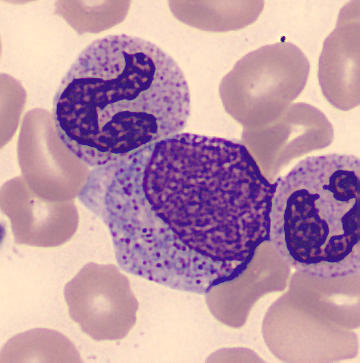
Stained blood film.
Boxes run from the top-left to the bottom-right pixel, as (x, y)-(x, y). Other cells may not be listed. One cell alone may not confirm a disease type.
3 cells are marked: neutrophil (2) and promyelocyte (1).
(50, 31)-(190, 212): neutrophil
(107, 131)-(274, 303): promyelocyte
(271, 151)-(360, 298): neutrophil